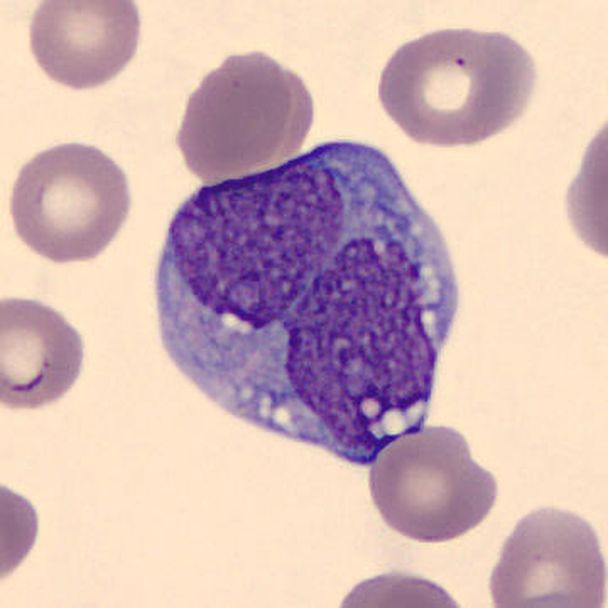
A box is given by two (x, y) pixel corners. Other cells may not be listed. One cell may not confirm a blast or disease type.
Microscope photo of a blood film.
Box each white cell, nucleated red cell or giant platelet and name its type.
Myeloblast: (150, 134)-(463, 469)